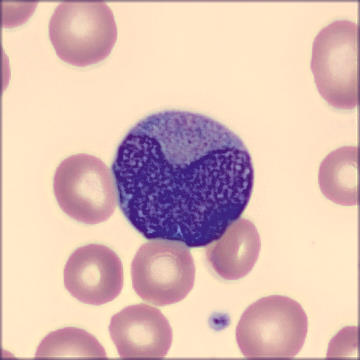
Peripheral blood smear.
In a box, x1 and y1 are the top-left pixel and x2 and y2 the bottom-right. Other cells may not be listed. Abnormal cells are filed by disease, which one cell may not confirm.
x1=109 y1=105 x2=257 y2=250: acute promyelocytic leukemia (AML-M3) cell